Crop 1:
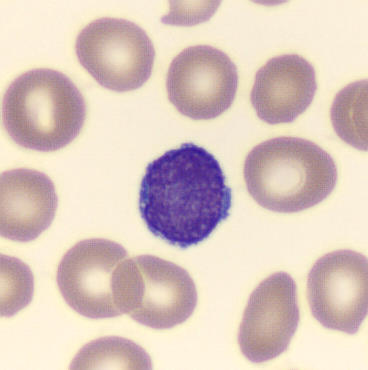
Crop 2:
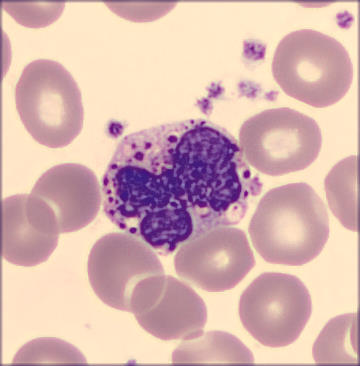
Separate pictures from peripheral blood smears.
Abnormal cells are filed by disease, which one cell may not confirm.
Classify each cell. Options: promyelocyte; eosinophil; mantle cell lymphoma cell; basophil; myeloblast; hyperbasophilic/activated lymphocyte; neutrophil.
Crop 1: hyperbasophilic/activated lymphocyte
Crop 2: basophil